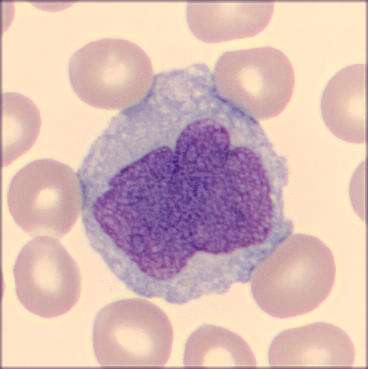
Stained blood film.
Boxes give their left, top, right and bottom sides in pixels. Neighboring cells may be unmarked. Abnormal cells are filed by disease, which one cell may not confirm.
left=77, top=61, right=289, bottom=306: monoblast